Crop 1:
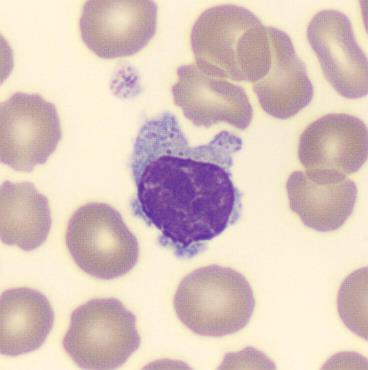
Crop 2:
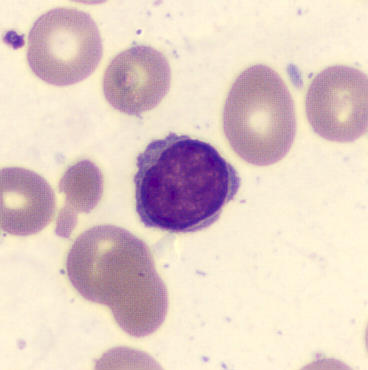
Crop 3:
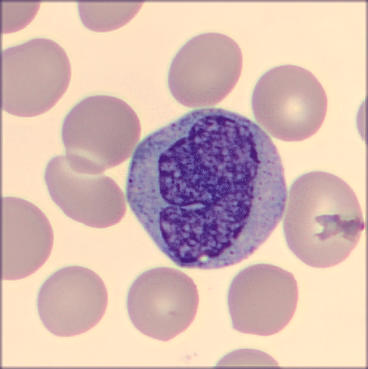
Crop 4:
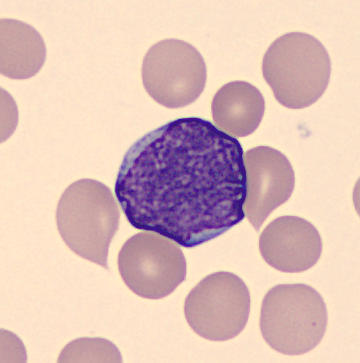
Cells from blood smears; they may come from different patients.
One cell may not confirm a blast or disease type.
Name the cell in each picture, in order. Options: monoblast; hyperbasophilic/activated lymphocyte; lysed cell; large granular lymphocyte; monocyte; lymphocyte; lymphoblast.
Crop 1: large granular lymphocyte
Crop 2: lymphocyte
Crop 3: monocyte
Crop 4: lymphoblast